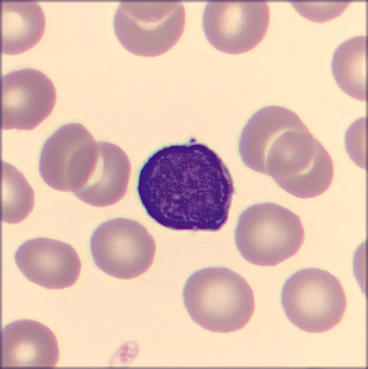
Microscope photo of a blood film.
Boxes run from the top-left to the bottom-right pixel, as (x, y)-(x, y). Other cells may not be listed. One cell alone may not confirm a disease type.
Lymphocyte: (135, 137)-(235, 233)